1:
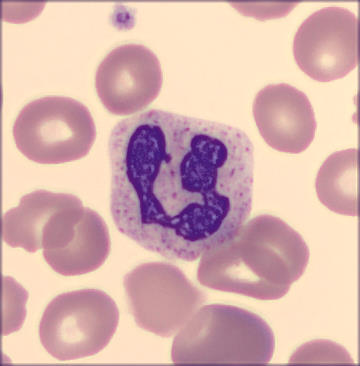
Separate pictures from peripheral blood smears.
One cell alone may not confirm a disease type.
Neutrophil.
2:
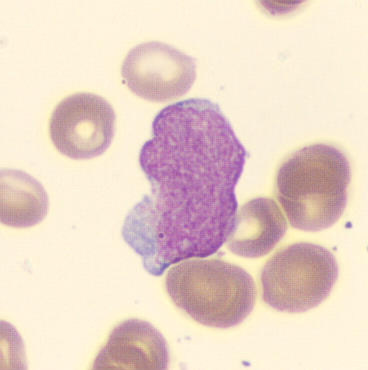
Acute promyelocytic leukemia (AML-M3) cell.
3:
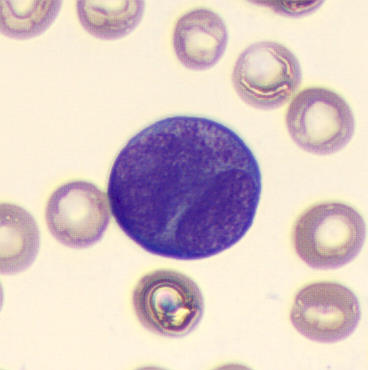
Acute promyelocytic leukemia (AML-M3) cell.